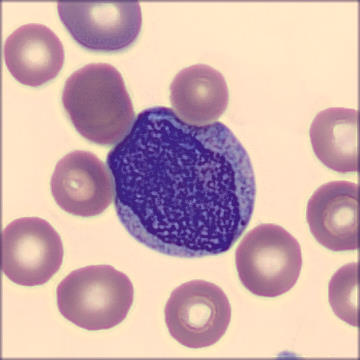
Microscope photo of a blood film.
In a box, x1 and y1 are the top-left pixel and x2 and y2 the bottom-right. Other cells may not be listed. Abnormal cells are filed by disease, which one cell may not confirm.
Acute promyelocytic leukemia (AML-M3) cell: x1=105 y1=105 x2=258 y2=260